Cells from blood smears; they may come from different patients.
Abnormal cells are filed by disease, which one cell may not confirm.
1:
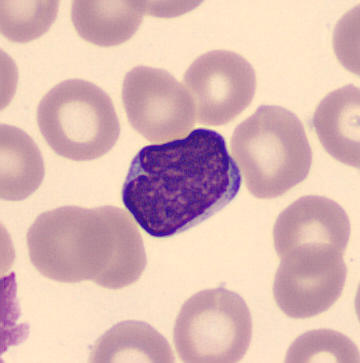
Chronic lymphocytic leukemia cell.
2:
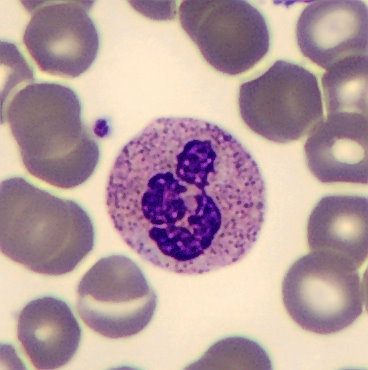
Neutrophil.
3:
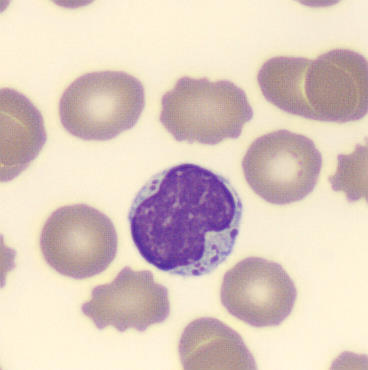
Large granular lymphocyte.